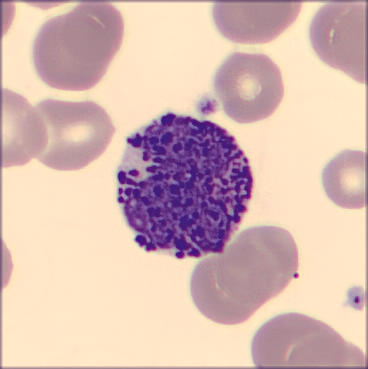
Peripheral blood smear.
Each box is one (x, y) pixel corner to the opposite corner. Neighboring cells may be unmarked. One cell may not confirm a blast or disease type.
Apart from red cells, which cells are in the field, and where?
Basophil: (113, 111) to (254, 260)